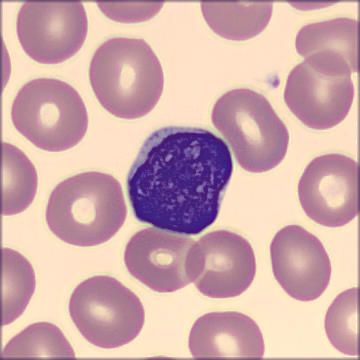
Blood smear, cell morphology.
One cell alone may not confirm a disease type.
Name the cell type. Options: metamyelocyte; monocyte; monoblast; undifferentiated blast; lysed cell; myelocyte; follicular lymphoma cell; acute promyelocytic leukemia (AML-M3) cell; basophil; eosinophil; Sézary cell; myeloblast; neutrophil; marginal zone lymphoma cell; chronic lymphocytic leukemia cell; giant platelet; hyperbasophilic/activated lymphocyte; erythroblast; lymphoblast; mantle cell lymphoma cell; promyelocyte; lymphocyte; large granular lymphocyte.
The cell is a chronic lymphocytic leukemia cell.